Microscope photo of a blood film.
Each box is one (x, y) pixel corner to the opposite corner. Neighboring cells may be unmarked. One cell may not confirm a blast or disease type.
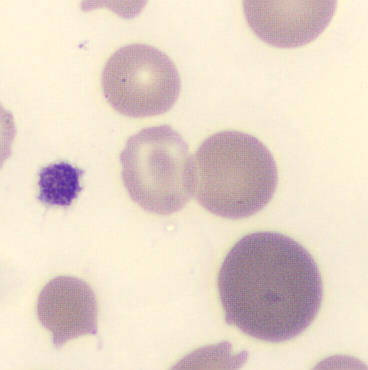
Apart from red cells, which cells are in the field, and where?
Giant platelet: (19, 157) to (96, 210)